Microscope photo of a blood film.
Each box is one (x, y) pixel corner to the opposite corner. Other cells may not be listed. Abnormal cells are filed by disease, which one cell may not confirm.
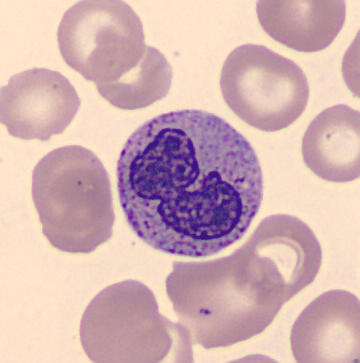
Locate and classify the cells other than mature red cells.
Metamyelocyte: (113, 106) to (264, 259)